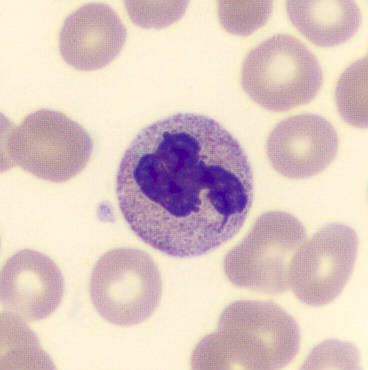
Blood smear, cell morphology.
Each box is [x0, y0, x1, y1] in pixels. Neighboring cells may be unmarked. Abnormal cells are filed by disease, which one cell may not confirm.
[113, 107, 256, 259]: neutrophil